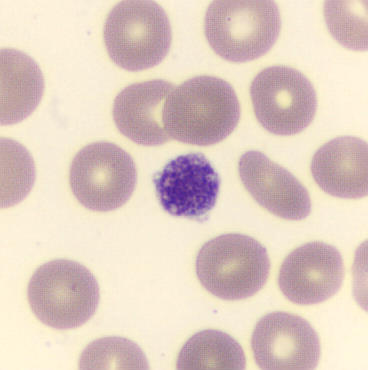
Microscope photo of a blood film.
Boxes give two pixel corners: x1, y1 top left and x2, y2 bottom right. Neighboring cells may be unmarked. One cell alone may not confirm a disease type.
Giant platelet: x1=151 y1=151 x2=225 y2=222